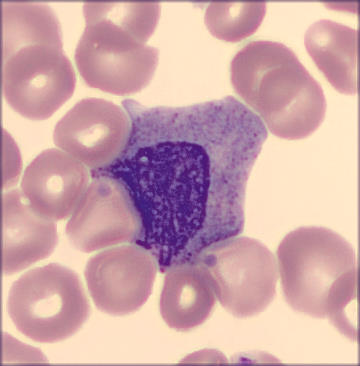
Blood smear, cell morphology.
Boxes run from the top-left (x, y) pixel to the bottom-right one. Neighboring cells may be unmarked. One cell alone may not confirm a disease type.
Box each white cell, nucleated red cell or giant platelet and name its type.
Myelocyte: (110, 98) to (266, 274)